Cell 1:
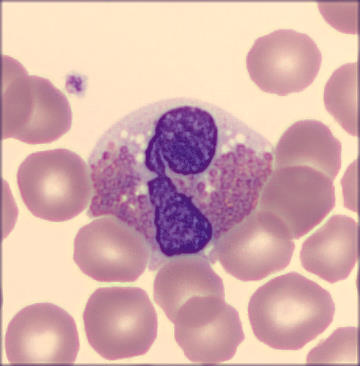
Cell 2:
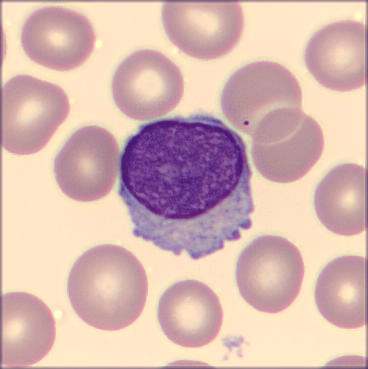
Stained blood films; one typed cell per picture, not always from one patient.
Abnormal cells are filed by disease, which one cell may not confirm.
Cell 1: eosinophil
Cell 2: marginal zone lymphoma cell